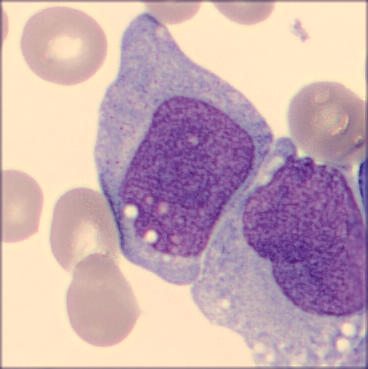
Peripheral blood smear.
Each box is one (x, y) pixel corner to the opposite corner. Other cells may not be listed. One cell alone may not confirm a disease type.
Monoblast: (92, 19) to (270, 288)
Monoblast: (191, 134) to (364, 369)